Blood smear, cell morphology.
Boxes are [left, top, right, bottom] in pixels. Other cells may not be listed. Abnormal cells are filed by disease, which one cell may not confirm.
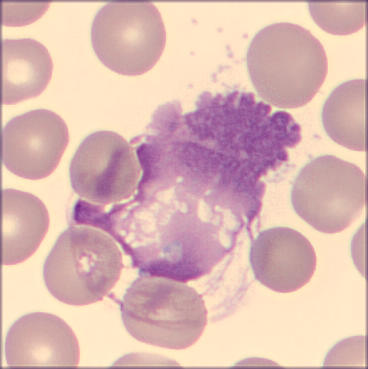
[110, 90, 291, 319]: lysed cell